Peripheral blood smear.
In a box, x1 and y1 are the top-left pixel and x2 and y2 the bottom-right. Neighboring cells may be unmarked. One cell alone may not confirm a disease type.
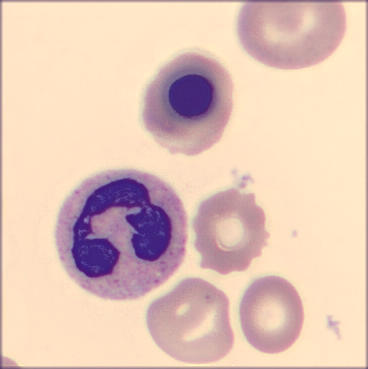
Neutrophil: x1=52 y1=167 x2=188 y2=302
Erythroblast: x1=142 y1=52 x2=234 y2=154